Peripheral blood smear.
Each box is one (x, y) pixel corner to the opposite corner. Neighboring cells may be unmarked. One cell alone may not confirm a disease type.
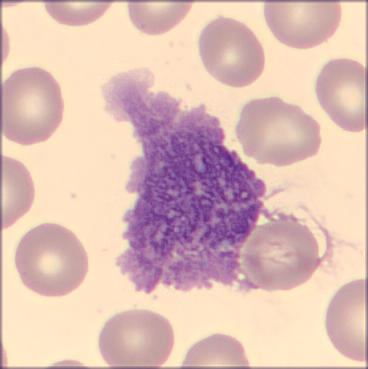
Lysed cell: (115, 90) to (263, 295)